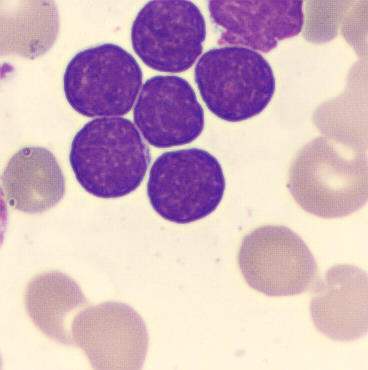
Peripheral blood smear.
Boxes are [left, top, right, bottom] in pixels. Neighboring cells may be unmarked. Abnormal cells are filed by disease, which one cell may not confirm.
6 cells are marked: follicular lymphoma cell (6).
Follicular lymphoma cell: [60, 43, 142, 118]
Follicular lymphoma cell: [67, 116, 149, 199]
Follicular lymphoma cell: [120, 0, 207, 65]
Follicular lymphoma cell: [134, 72, 206, 149]
Follicular lymphoma cell: [144, 145, 229, 225]
Follicular lymphoma cell: [185, 39, 262, 128]